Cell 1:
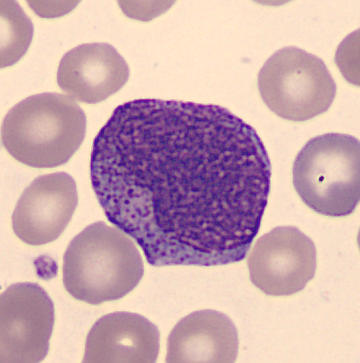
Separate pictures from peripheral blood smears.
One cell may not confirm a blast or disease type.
Promyelocyte.
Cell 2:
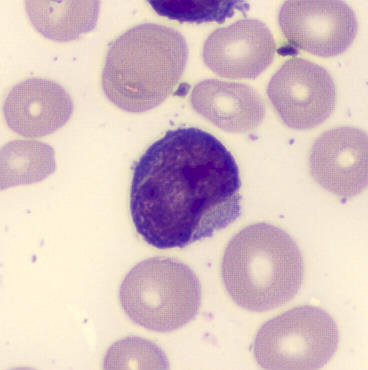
Lymphoblast.
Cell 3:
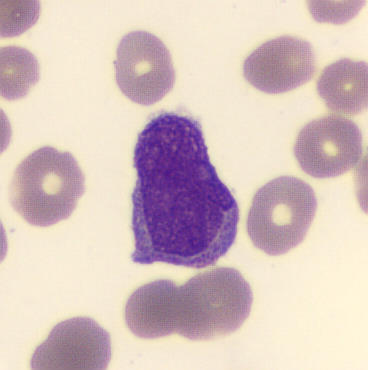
Acute promyelocytic leukemia (AML-M3) cell.
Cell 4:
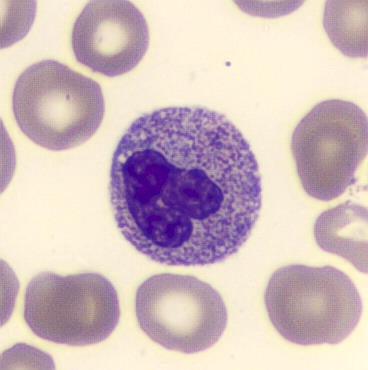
Neutrophil.